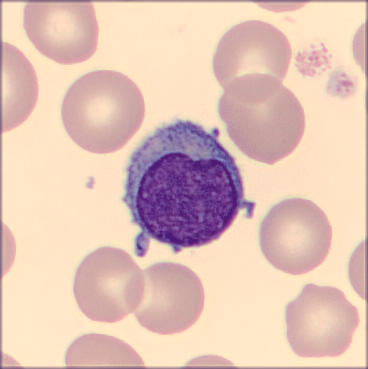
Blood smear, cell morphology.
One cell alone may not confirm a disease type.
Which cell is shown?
Lymphocyte.